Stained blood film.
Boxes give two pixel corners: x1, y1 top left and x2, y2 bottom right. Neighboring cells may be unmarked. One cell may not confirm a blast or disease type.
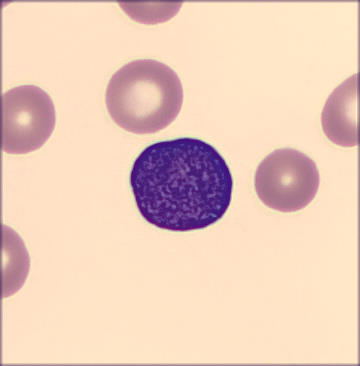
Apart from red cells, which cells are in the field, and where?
Lymphoblast: x1=127 y1=134 x2=234 y2=232